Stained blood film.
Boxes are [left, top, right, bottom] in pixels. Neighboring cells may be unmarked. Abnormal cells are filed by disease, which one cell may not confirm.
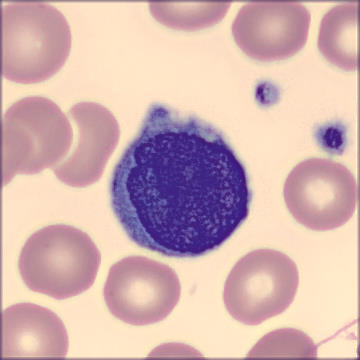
[108, 105, 252, 260]: undifferentiated blast